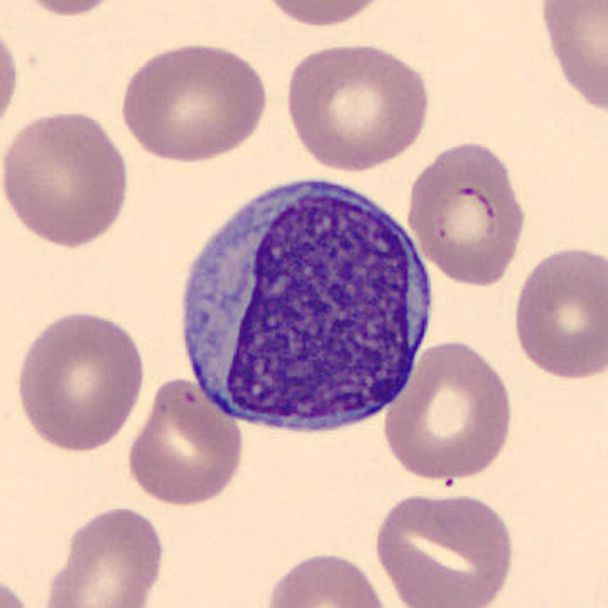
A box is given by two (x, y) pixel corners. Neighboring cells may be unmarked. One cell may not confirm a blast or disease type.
Stained blood film.
Monoblast: (180, 179)-(434, 434)